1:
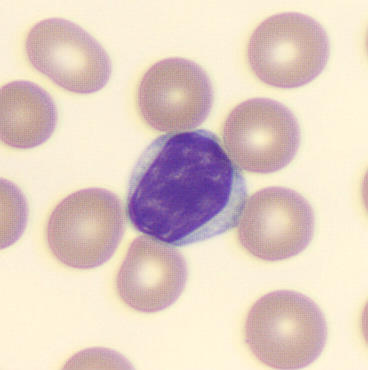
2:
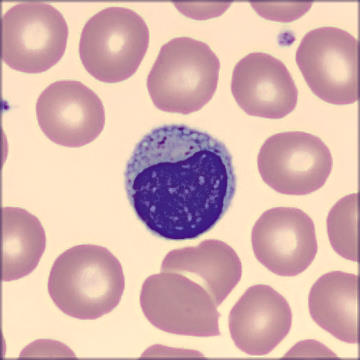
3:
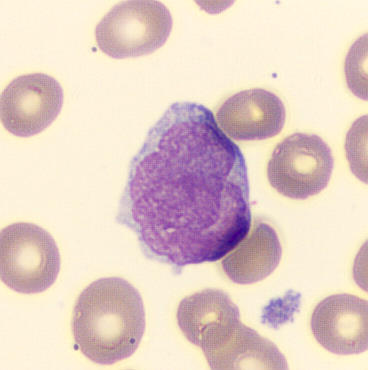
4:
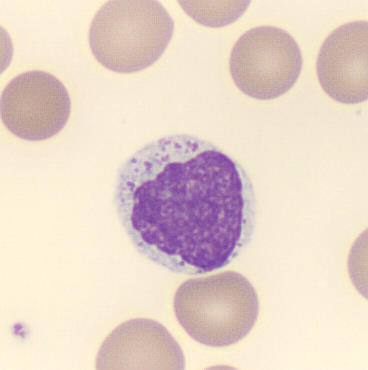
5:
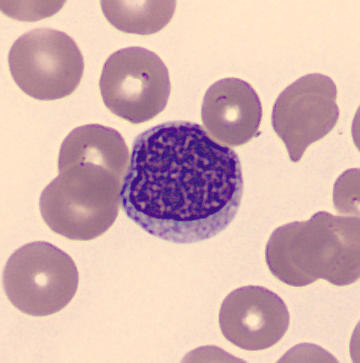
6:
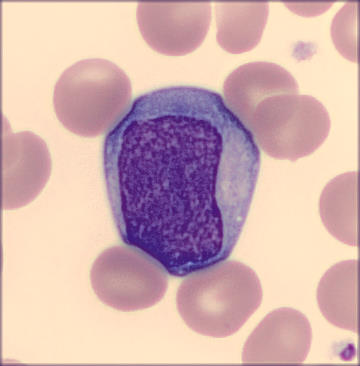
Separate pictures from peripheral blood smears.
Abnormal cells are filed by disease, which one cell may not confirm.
1: chronic lymphocytic leukemia cell
2: large granular lymphocyte
3: acute promyelocytic leukemia (AML-M3) cell
4: large granular lymphocyte
5: metamyelocyte
6: hyperbasophilic/activated lymphocyte